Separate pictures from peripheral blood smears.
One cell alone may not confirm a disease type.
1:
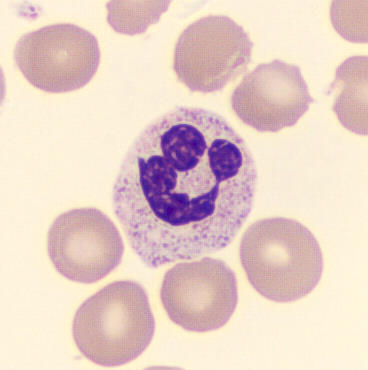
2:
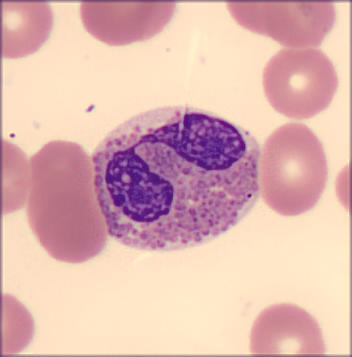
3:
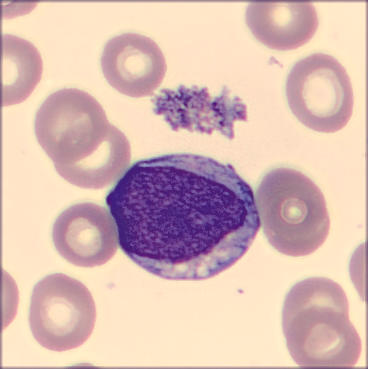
1: neutrophil
2: eosinophil
3: myeloblast